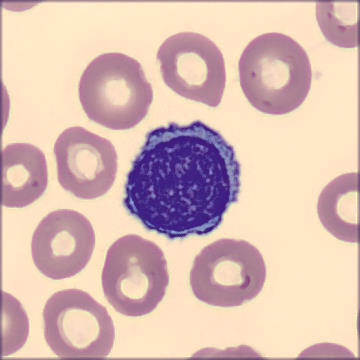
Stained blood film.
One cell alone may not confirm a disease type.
This is a mantle cell lymphoma cell.